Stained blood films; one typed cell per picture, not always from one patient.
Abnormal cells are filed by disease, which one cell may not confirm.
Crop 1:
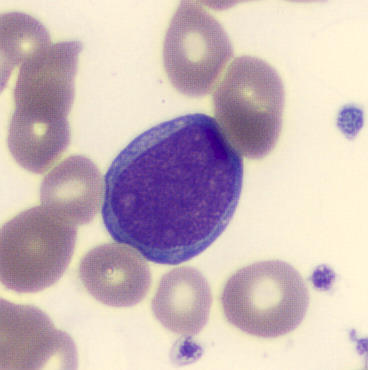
Myeloblast.
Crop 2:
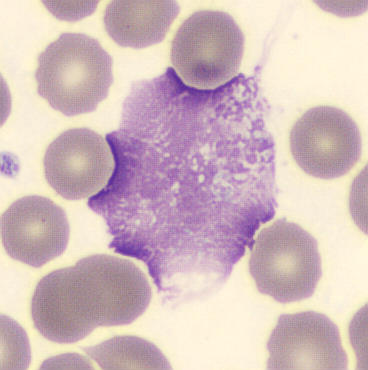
Lysed cell.
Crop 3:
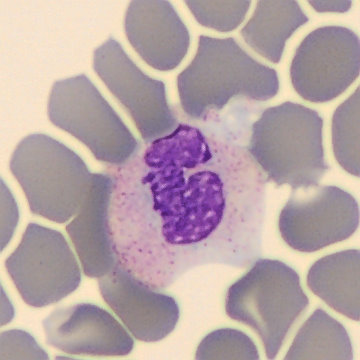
Neutrophil.
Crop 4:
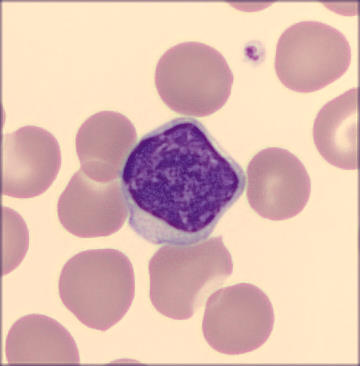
Chronic lymphocytic leukemia cell.
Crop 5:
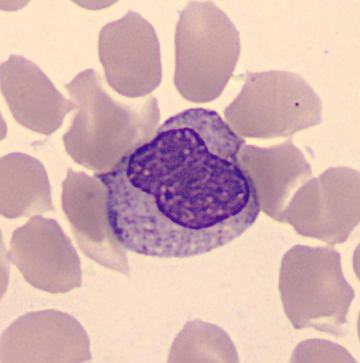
Metamyelocyte.
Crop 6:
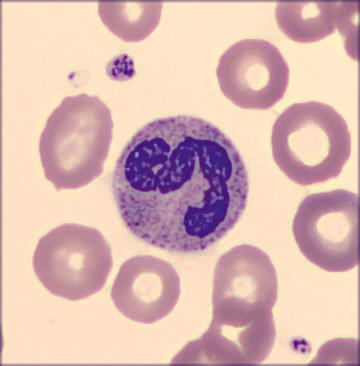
Neutrophil.